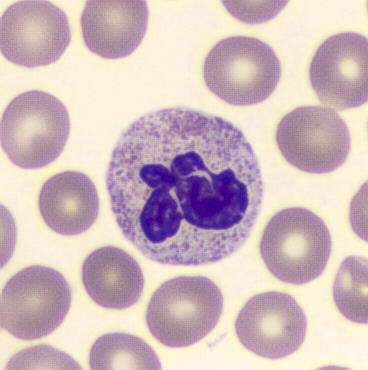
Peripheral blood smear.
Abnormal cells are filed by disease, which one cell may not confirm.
Cell type: neutrophil.